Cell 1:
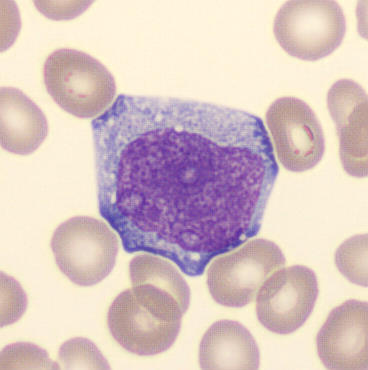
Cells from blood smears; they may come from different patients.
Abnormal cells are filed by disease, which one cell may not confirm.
Monoblast.
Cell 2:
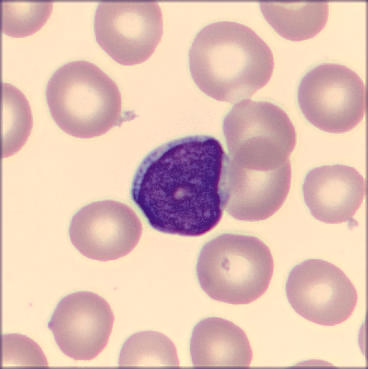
Lymphocyte.
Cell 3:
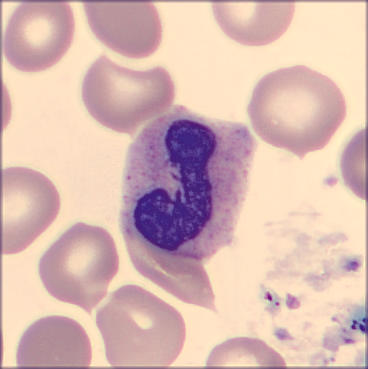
Neutrophil.
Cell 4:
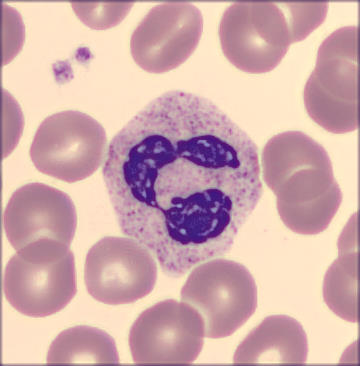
Neutrophil.